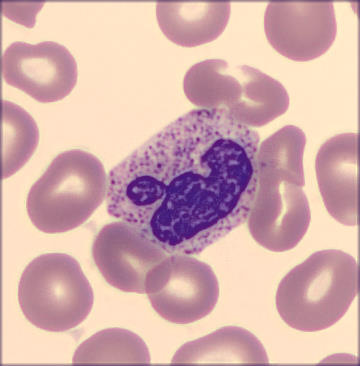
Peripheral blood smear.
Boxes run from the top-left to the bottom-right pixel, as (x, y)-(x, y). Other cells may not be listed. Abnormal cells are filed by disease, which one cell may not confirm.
Neutrophil: (106, 106)-(261, 257)